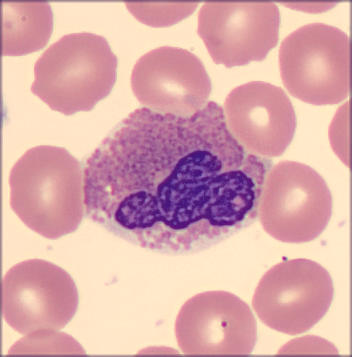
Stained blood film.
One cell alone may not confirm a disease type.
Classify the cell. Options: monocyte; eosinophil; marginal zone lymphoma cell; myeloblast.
Eosinophil.